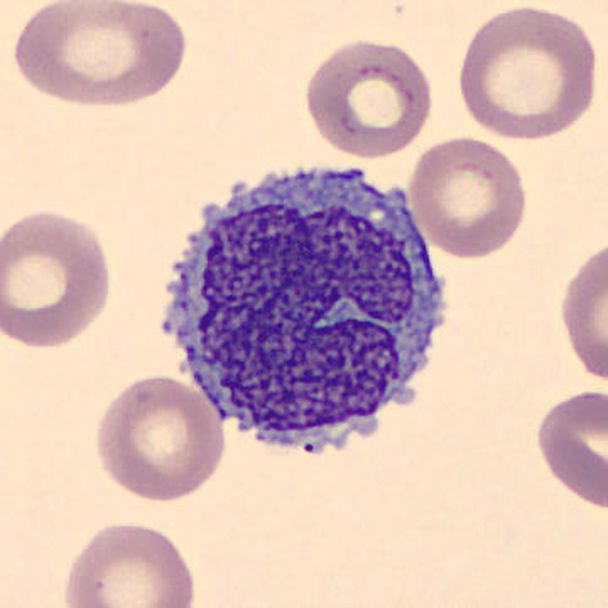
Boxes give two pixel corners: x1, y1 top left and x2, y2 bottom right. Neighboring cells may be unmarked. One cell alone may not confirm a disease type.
Blood smear, cell morphology.
x1=146 y1=165 x2=422 y2=453: monoblast